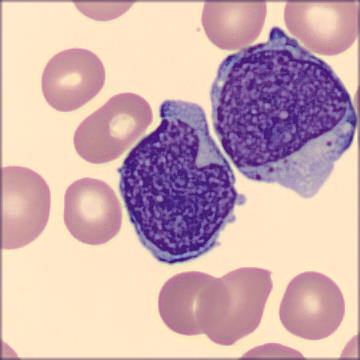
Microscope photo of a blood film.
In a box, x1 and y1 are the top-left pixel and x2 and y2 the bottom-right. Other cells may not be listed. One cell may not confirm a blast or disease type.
x1=117 y1=100 x2=238 y2=265: undifferentiated blast
x1=206 y1=29 x2=356 y2=198: undifferentiated blast